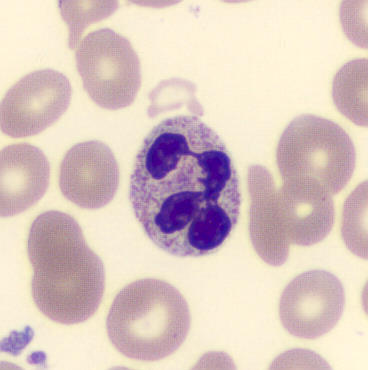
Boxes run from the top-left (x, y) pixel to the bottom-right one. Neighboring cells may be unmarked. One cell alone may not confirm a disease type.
Microscope photo of a blood film.
Neutrophil: (127, 115) to (243, 260)